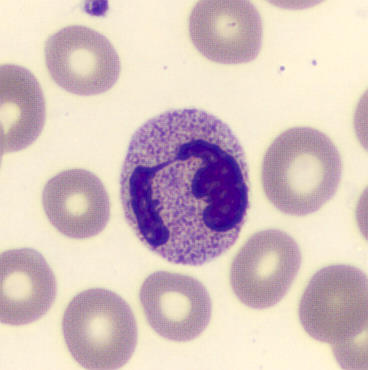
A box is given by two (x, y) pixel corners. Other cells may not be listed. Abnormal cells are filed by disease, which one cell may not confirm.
Peripheral blood smear.
Neutrophil: (116, 106)-(255, 268)